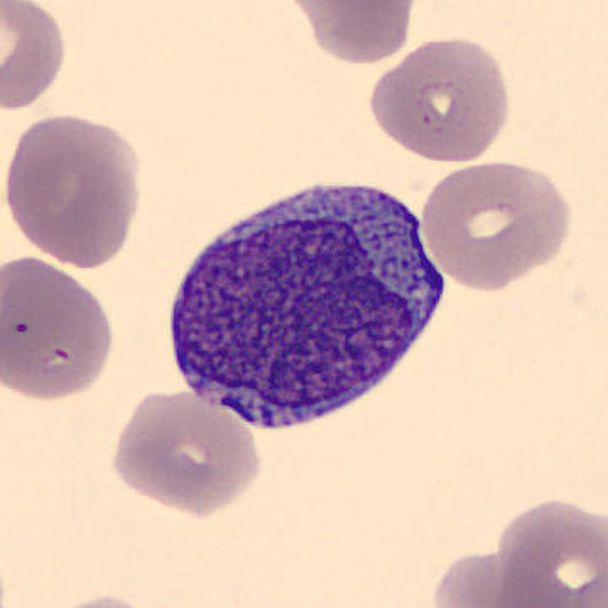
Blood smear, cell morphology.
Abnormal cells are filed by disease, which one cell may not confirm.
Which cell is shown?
The cell is a myeloblast.